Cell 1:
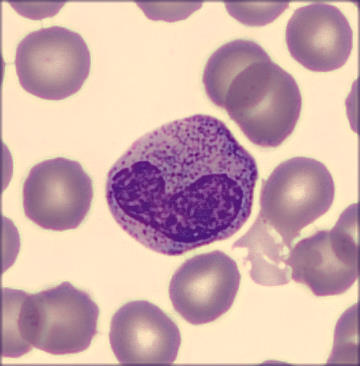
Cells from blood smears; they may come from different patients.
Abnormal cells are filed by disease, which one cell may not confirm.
Metamyelocyte.
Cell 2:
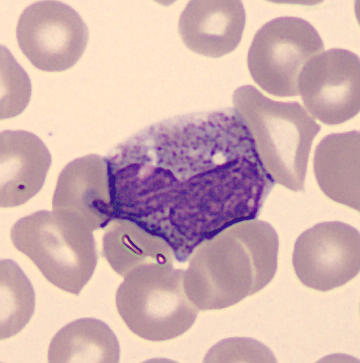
Metamyelocyte.